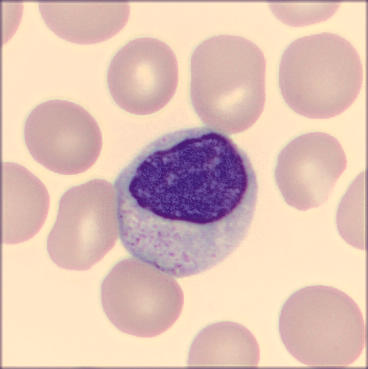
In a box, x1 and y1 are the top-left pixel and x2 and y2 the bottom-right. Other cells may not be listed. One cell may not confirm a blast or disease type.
Blood smear, cell morphology.
Large granular lymphocyte: x1=114 y1=124 x2=257 y2=278